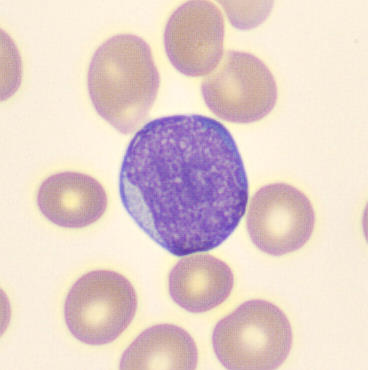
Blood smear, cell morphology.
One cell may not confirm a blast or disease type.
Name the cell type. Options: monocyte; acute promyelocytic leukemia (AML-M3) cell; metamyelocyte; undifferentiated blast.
Undifferentiated blast.